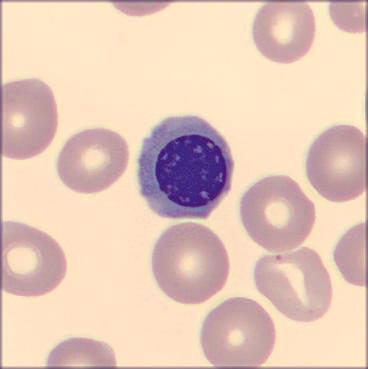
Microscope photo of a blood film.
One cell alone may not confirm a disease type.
Erythroblast.